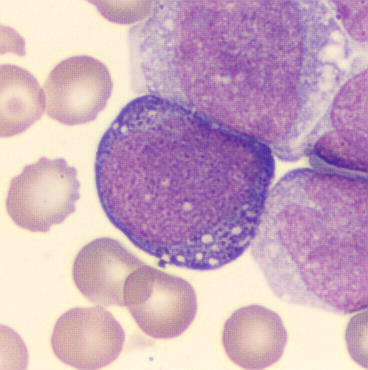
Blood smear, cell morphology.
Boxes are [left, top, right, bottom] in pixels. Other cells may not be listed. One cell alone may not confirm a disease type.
Monoblast: [91, 93, 270, 272]
Monoblast: [132, 0, 304, 148]